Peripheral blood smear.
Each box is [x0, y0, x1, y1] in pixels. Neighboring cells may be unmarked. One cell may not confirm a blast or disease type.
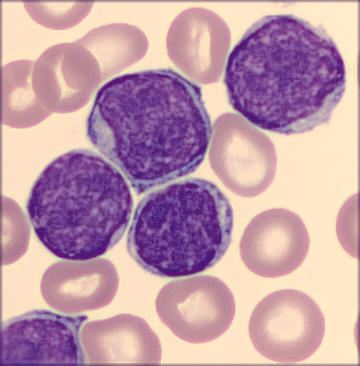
4 cells are marked: chronic lymphocytic leukemia cell (4).
Chronic lymphocytic leukemia cell: [26, 149, 130, 260]
Chronic lymphocytic leukemia cell: [87, 67, 212, 188]
Chronic lymphocytic leukemia cell: [127, 176, 235, 277]
Chronic lymphocytic leukemia cell: [223, 13, 347, 136]